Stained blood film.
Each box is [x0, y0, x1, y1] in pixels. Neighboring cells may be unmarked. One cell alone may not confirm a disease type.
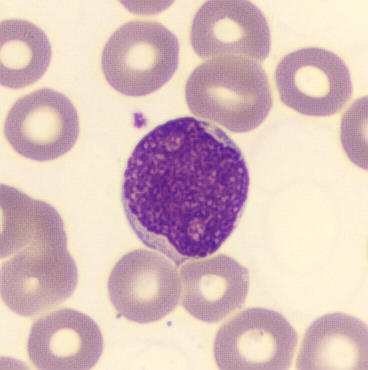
Myeloblast: [118, 115, 253, 263]